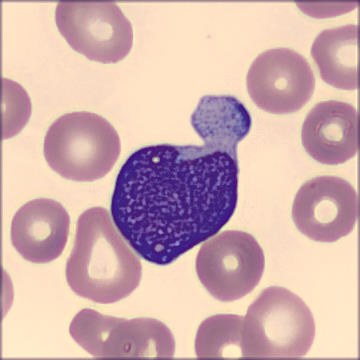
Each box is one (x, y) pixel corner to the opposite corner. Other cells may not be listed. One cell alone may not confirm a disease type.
Blood smear, cell morphology.
Undifferentiated blast: (108, 140) to (239, 265)